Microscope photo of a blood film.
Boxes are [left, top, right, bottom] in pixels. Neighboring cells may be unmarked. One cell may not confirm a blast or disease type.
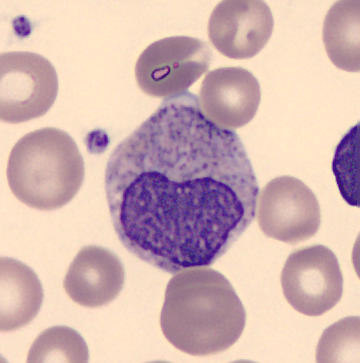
Myelocyte: [101, 96, 260, 274]